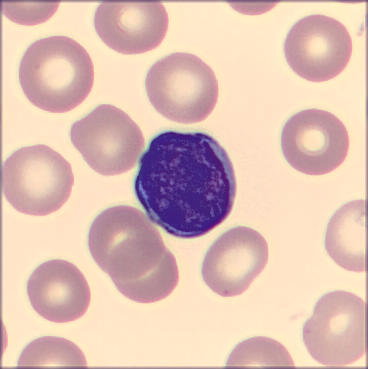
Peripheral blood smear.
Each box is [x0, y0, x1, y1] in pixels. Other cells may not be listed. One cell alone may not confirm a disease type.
[133, 127, 237, 239]: chronic lymphocytic leukemia cell